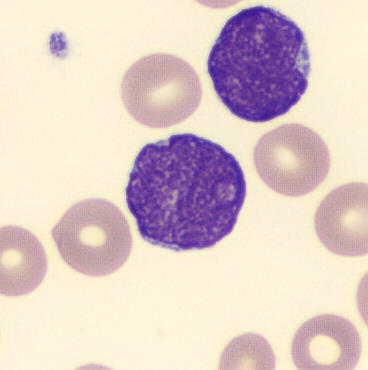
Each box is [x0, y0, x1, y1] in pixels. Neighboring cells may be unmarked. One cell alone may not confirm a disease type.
Stained blood film.
[125, 131, 247, 253]: mantle cell lymphoma cell
[205, 4, 314, 123]: mantle cell lymphoma cell